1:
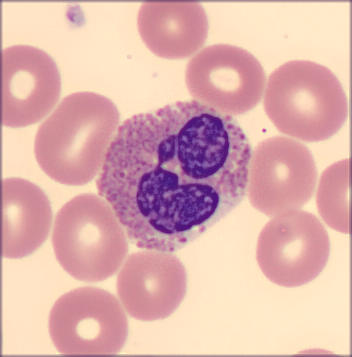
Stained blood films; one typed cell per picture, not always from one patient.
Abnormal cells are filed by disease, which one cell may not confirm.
Eosinophil.
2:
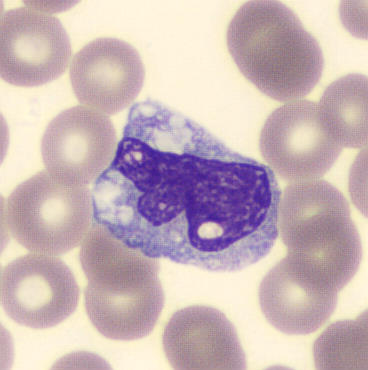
Monocyte.